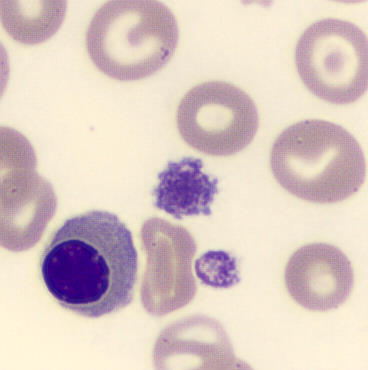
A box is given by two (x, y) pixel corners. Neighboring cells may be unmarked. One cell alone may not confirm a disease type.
Stained blood film.
(133, 155)-(234, 264): giant platelet